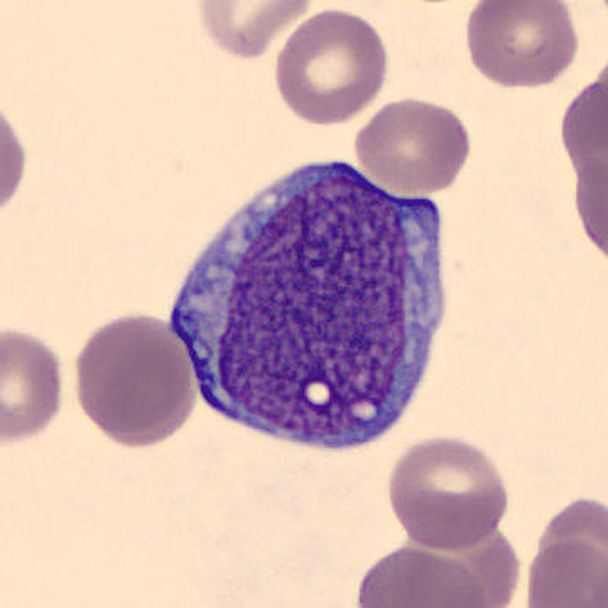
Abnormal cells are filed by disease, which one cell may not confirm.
Peripheral blood smear.
The cell is a myeloblast.